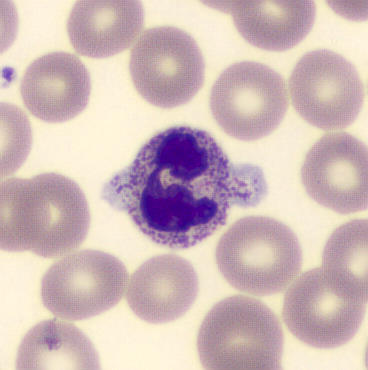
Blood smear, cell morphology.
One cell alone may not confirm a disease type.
Neutrophil.